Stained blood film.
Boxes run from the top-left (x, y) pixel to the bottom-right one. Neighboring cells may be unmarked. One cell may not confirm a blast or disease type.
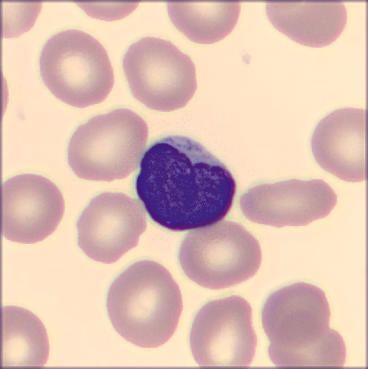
Chronic lymphocytic leukemia cell: (133, 133) to (235, 231)